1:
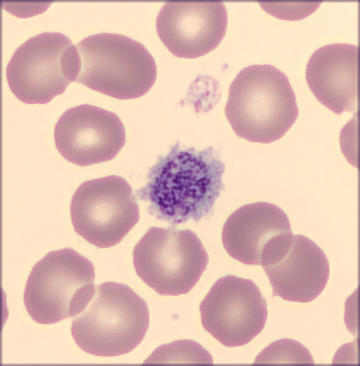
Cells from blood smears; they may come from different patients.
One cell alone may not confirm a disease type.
Giant platelet.
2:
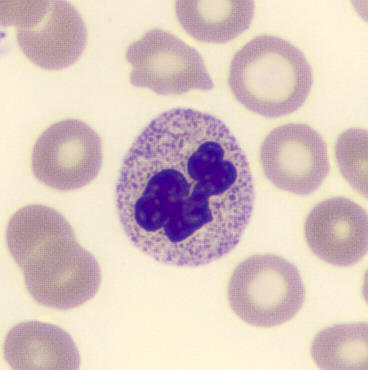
Neutrophil.
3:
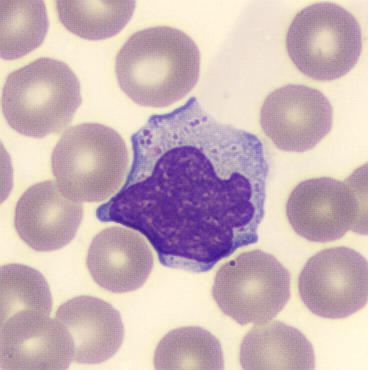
Large granular lymphocyte.